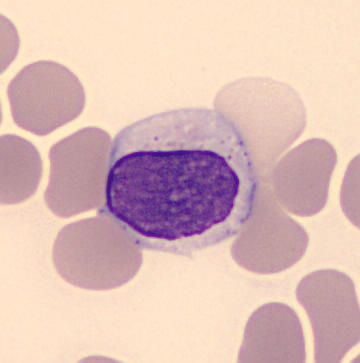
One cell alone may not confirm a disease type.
Blood smear, cell morphology.
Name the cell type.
Large granular lymphocyte.